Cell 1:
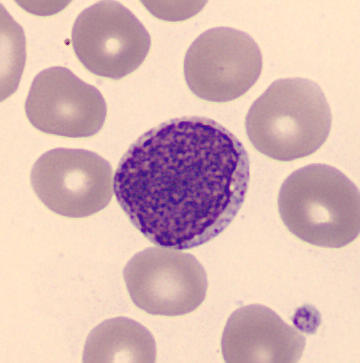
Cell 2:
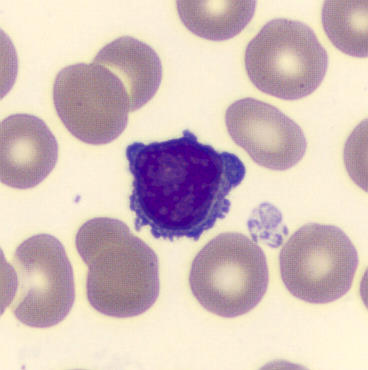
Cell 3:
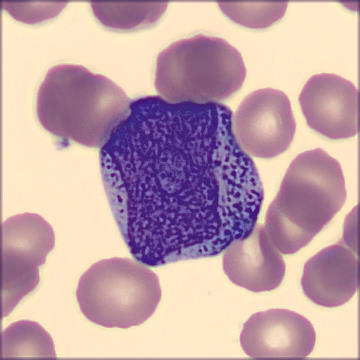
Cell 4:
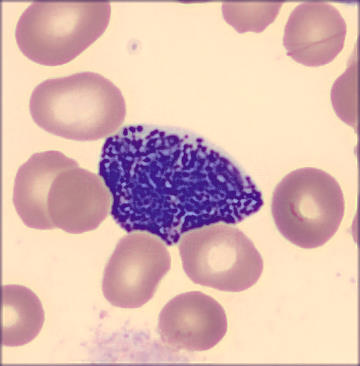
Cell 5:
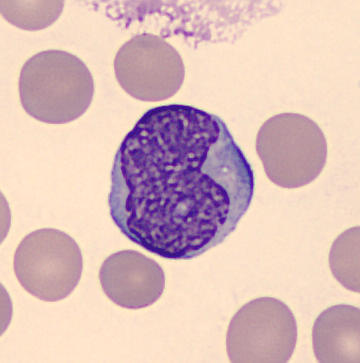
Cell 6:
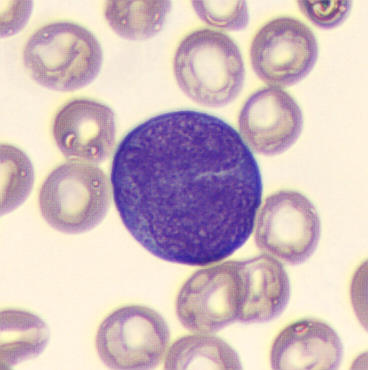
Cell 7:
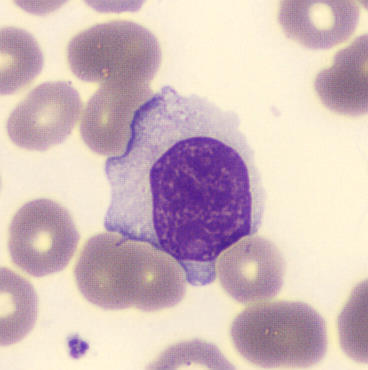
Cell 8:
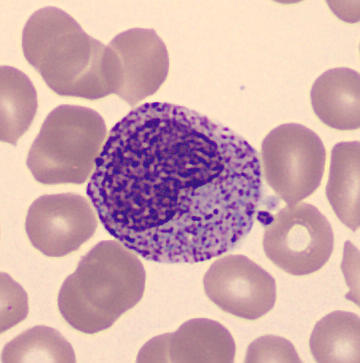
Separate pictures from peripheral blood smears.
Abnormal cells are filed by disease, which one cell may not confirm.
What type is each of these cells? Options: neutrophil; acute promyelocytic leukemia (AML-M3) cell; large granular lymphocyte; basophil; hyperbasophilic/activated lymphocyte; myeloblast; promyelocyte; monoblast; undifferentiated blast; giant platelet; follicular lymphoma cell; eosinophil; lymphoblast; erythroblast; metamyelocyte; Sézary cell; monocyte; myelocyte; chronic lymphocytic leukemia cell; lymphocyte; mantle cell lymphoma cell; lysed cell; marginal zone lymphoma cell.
Cell 1: myelocyte
Cell 2: lymphocyte
Cell 3: acute promyelocytic leukemia (AML-M3) cell
Cell 4: basophil
Cell 5: mantle cell lymphoma cell
Cell 6: acute promyelocytic leukemia (AML-M3) cell
Cell 7: hyperbasophilic/activated lymphocyte
Cell 8: myelocyte